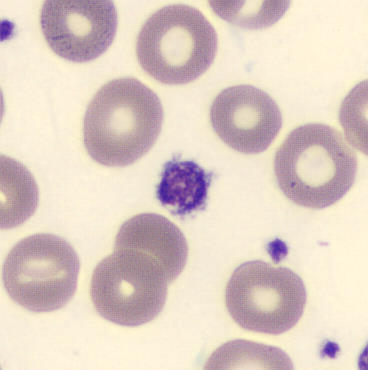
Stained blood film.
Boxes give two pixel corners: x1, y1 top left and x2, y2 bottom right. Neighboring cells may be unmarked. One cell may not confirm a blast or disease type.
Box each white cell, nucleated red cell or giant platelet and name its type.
Giant platelet: x1=148 y1=149 x2=228 y2=209